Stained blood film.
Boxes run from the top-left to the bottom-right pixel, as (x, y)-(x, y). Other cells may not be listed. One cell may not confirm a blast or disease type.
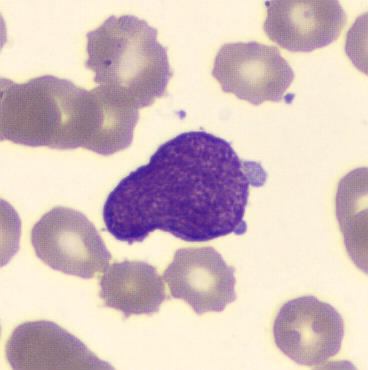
(101, 128)-(259, 244): acute promyelocytic leukemia (AML-M3) cell